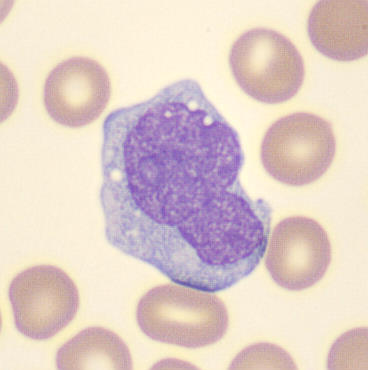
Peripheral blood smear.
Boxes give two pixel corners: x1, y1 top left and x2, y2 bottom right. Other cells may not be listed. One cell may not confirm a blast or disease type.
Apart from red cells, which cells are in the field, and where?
Monocyte: x1=96 y1=69 x2=274 y2=296